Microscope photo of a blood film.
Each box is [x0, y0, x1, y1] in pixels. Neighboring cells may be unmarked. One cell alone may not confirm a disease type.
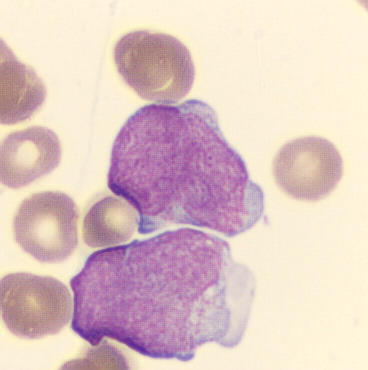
[71, 224, 251, 364]: acute promyelocytic leukemia (AML-M3) cell
[103, 97, 265, 242]: acute promyelocytic leukemia (AML-M3) cell